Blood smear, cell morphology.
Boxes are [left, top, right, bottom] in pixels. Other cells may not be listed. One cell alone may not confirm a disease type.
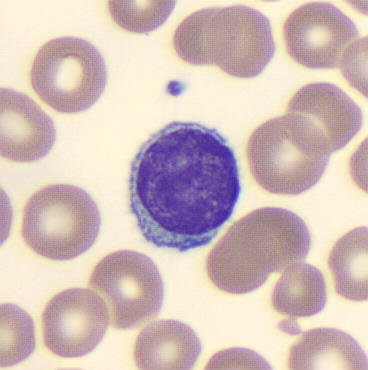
Chronic lymphocytic leukemia cell: [125, 119, 243, 253]